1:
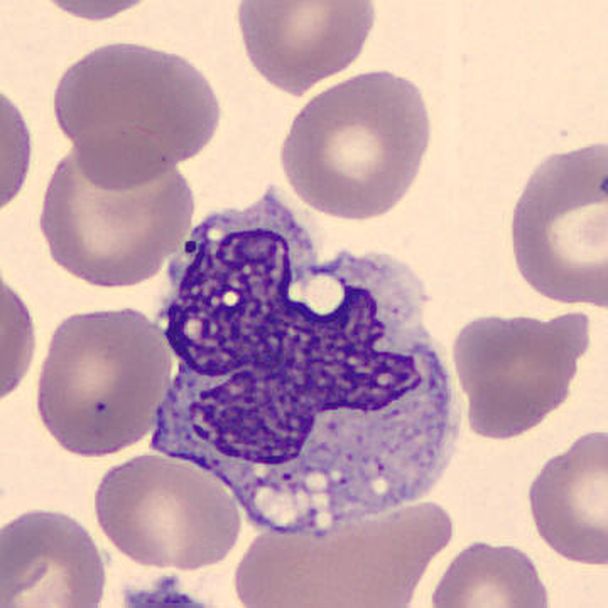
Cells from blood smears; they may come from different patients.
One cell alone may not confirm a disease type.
Monocyte.
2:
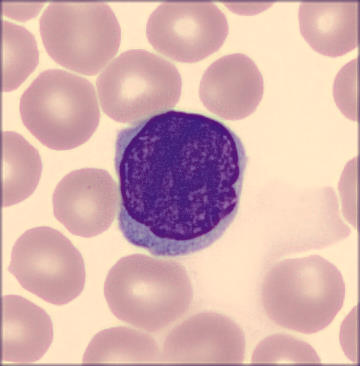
Sézary cell.